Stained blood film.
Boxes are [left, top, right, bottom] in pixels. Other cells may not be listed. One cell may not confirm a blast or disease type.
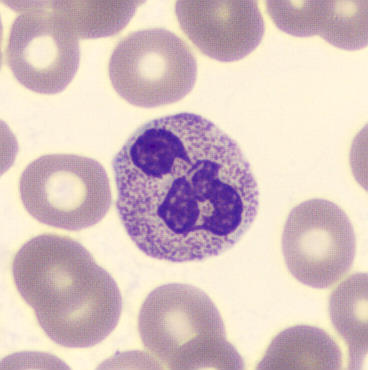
Neutrophil: [111, 109, 262, 265]